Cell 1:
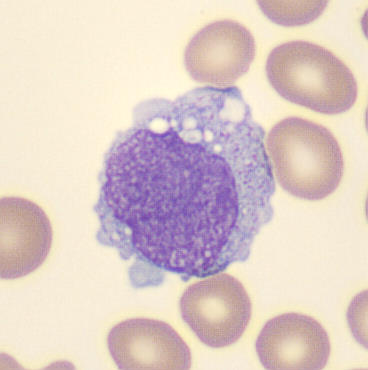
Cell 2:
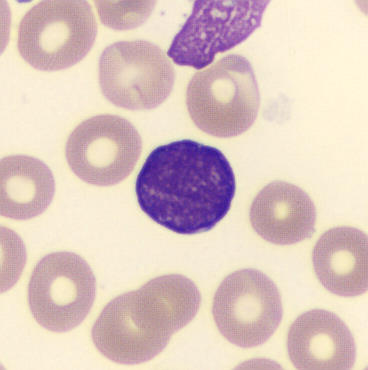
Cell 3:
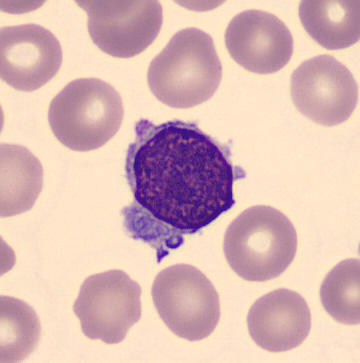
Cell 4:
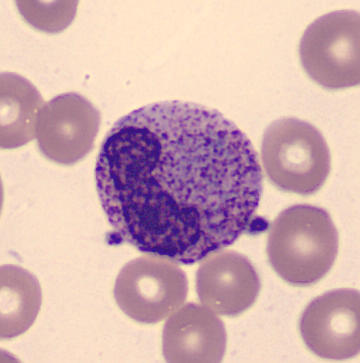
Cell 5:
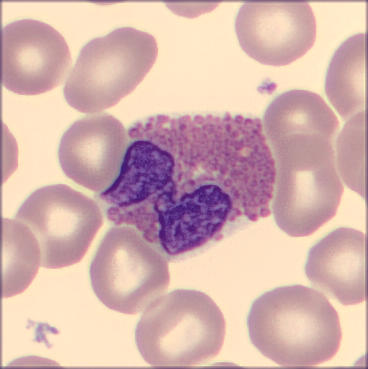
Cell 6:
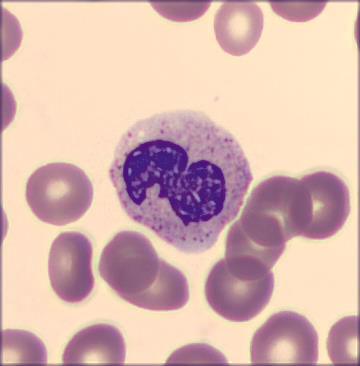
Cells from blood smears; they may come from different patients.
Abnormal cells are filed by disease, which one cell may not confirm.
Cell 1: monocyte
Cell 2: mantle cell lymphoma cell
Cell 3: chronic lymphocytic leukemia cell
Cell 4: metamyelocyte
Cell 5: eosinophil
Cell 6: neutrophil